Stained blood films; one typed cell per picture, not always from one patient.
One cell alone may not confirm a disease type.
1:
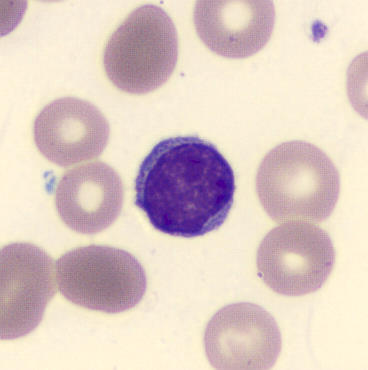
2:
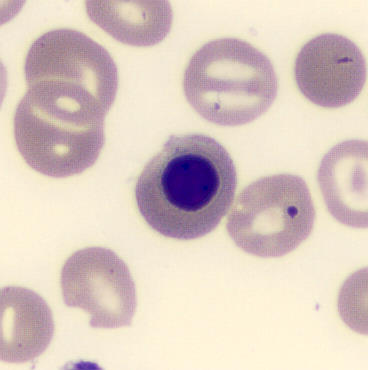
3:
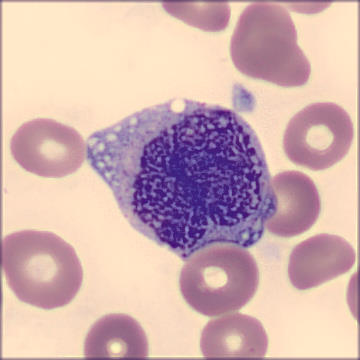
1: lymphocyte
2: erythroblast
3: acute promyelocytic leukemia (AML-M3) cell